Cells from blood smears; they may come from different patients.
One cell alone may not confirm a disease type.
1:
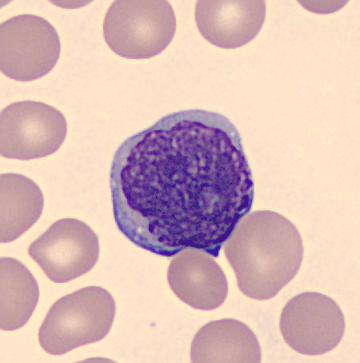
Lymphoblast.
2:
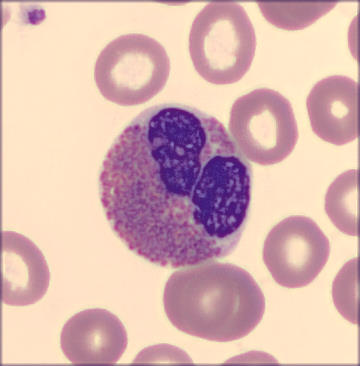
Eosinophil.
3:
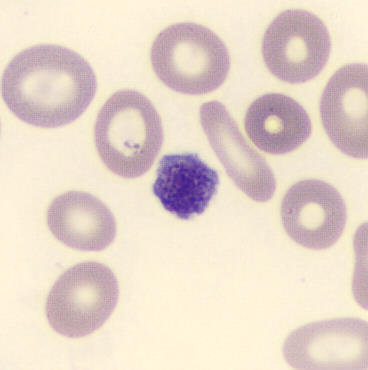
Giant platelet.